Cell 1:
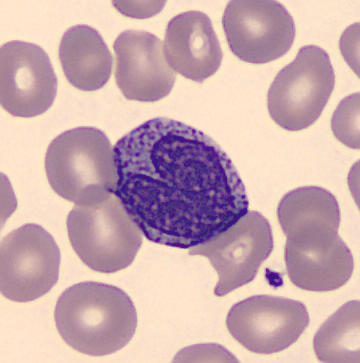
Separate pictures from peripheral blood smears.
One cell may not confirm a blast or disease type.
Metamyelocyte.
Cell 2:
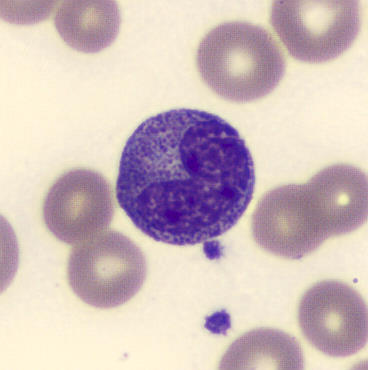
Metamyelocyte.
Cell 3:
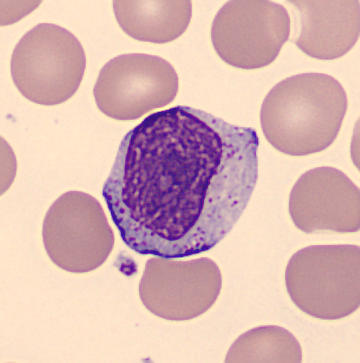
Large granular lymphocyte.